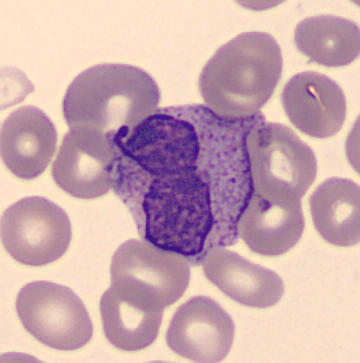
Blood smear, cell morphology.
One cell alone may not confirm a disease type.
Classified as a metamyelocyte.